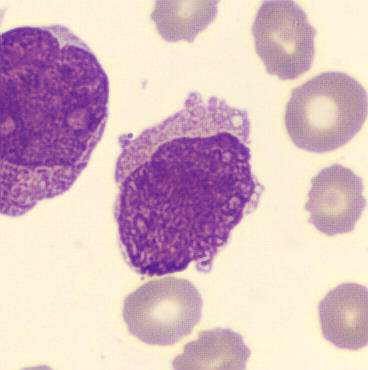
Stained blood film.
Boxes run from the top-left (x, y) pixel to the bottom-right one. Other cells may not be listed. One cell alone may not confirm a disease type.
Acute promyelocytic leukemia (AML-M3) cell: (110, 95) to (264, 280)